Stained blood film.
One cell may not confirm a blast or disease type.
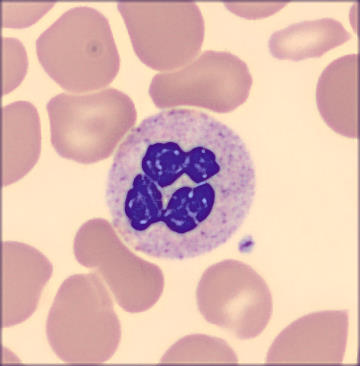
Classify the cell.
This is a neutrophil.